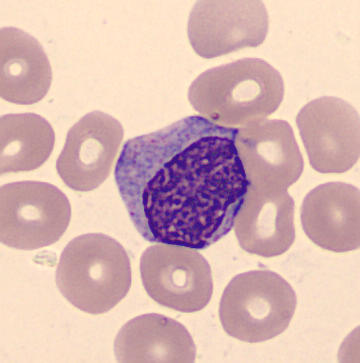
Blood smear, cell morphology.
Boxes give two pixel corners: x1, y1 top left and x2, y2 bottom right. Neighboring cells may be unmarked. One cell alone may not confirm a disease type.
Monocyte: x1=113 y1=114 x2=253 y2=252